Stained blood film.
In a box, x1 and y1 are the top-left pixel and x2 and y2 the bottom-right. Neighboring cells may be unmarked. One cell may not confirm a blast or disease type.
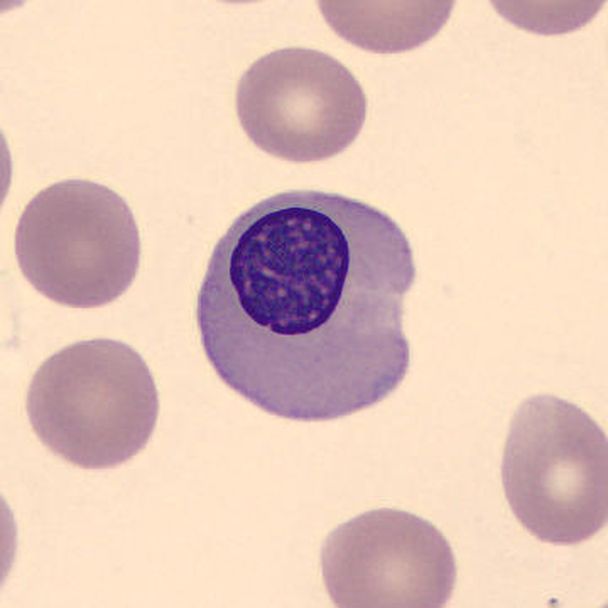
Erythroblast: x1=193 y1=189 x2=418 y2=425